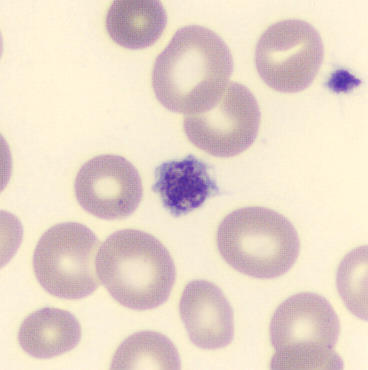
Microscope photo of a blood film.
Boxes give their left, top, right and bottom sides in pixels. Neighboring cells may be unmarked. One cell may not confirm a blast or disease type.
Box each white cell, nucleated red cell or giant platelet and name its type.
Giant platelet: left=139, top=137, right=224, bottom=212